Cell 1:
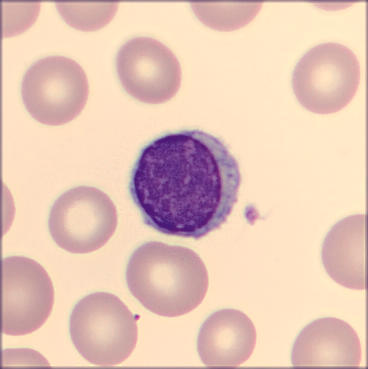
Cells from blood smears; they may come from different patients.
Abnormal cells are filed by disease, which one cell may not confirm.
Marginal zone lymphoma cell.
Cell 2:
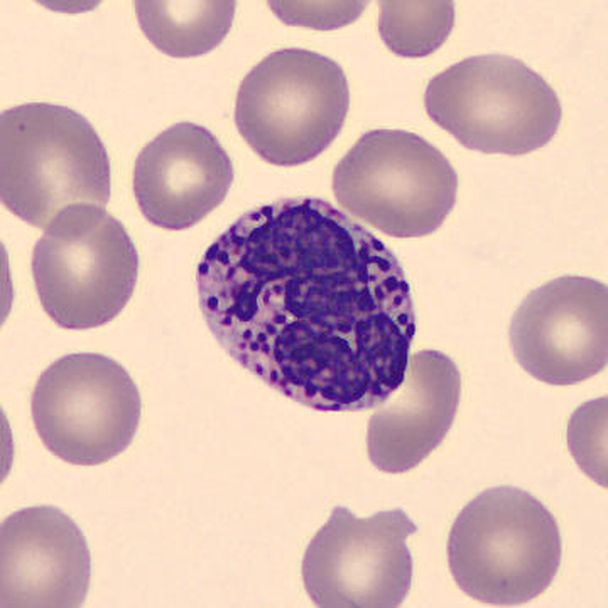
Basophil.
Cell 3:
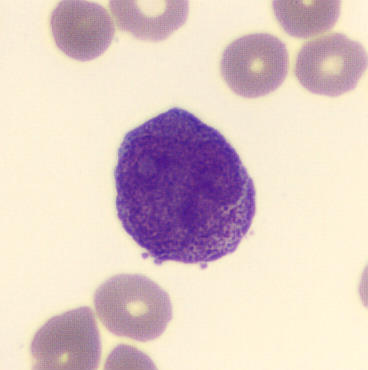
Acute promyelocytic leukemia (AML-M3) cell.
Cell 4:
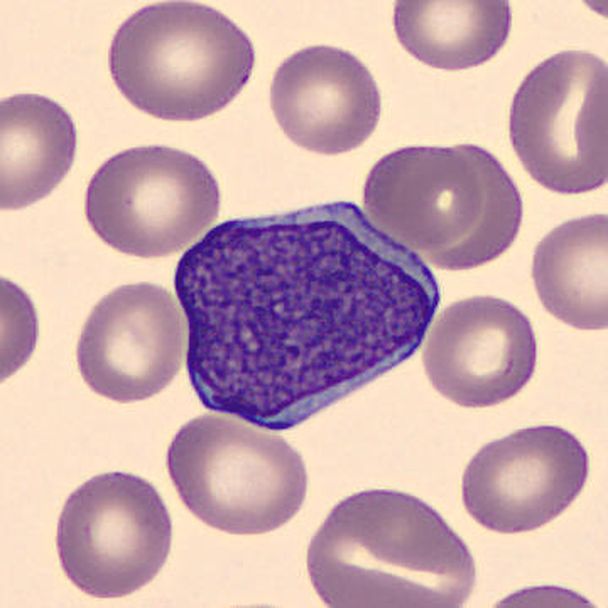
Myeloblast.
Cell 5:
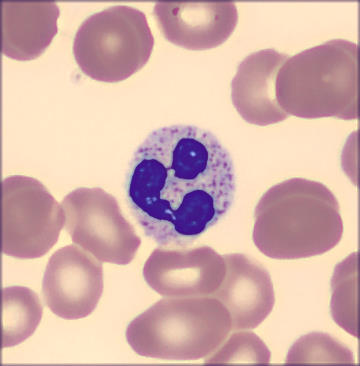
Neutrophil.
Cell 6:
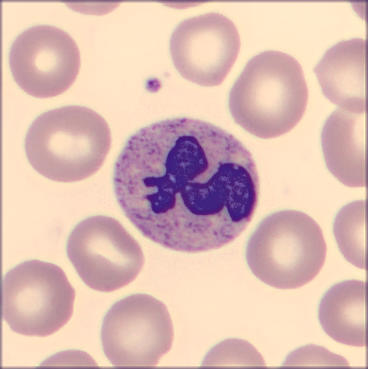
Neutrophil.